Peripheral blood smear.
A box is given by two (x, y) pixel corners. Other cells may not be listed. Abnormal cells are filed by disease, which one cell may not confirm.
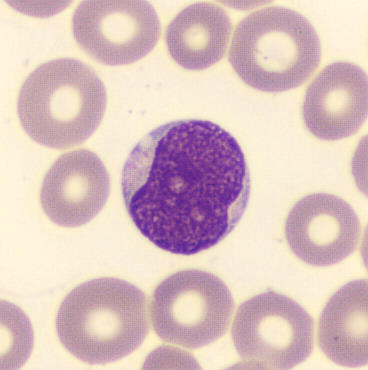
Monoblast: (120, 116)-(254, 258)